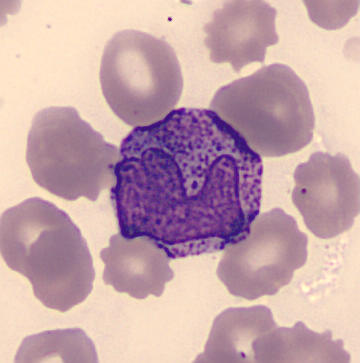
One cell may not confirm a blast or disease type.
Microscope photo of a blood film.
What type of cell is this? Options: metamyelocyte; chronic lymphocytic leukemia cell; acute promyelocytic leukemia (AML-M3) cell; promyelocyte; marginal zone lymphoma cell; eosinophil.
This is a metamyelocyte.